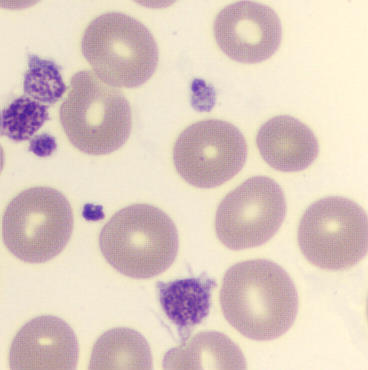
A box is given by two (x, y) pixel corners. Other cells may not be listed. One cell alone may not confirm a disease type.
Peripheral blood smear.
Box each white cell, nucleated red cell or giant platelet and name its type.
Giant platelet: (141, 265)-(221, 335)